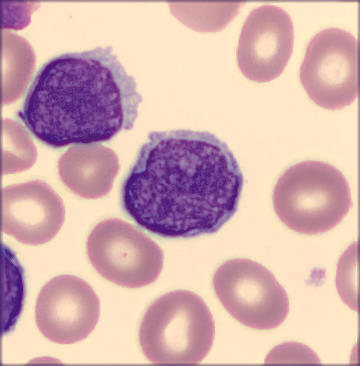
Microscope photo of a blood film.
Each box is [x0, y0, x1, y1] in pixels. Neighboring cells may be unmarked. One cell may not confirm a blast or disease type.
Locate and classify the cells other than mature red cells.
Chronic lymphocytic leukemia cell: [21, 46, 141, 148]
Chronic lymphocytic leukemia cell: [120, 125, 244, 240]